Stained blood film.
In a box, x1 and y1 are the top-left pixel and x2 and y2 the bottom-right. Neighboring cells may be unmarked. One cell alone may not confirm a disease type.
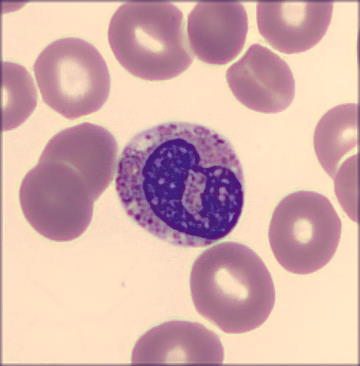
Eosinophil: x1=115 y1=119 x2=247 y2=249